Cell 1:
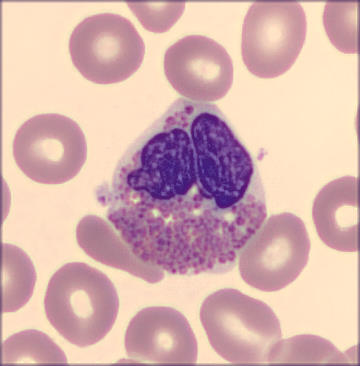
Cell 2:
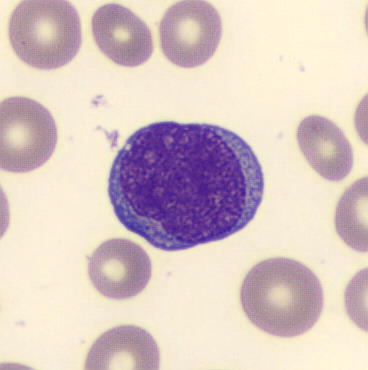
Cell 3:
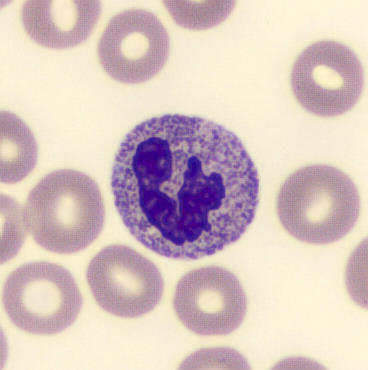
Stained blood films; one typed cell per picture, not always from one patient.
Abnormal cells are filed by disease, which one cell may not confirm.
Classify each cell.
Cell 1: eosinophil
Cell 2: undifferentiated blast
Cell 3: neutrophil